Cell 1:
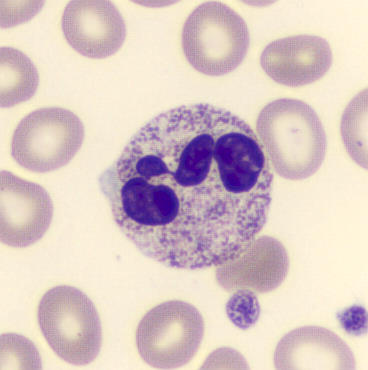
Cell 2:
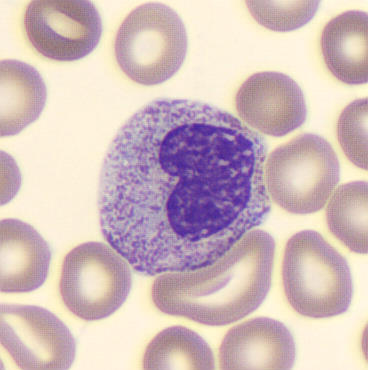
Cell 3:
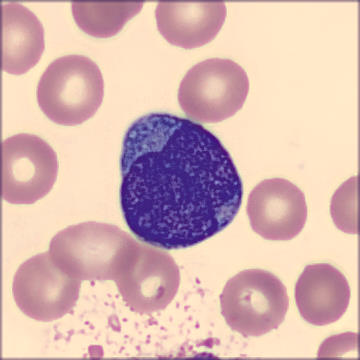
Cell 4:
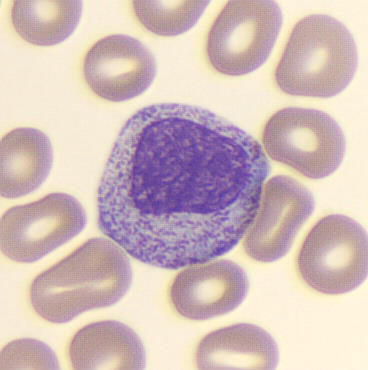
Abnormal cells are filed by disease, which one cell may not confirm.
Separate pictures from peripheral blood smears.
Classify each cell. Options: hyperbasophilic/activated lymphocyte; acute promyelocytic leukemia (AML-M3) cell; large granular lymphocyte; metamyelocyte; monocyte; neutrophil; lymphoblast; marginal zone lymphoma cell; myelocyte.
Cell 1: neutrophil
Cell 2: metamyelocyte
Cell 3: acute promyelocytic leukemia (AML-M3) cell
Cell 4: myelocyte